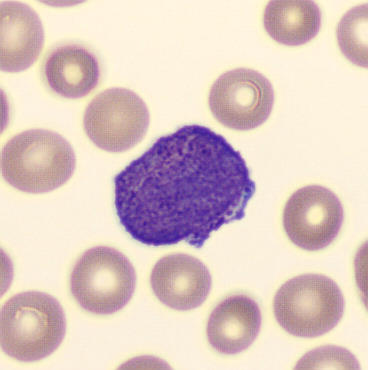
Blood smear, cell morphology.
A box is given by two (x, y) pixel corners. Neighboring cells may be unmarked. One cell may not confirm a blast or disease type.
(110, 122)-(257, 250): acute promyelocytic leukemia (AML-M3) cell